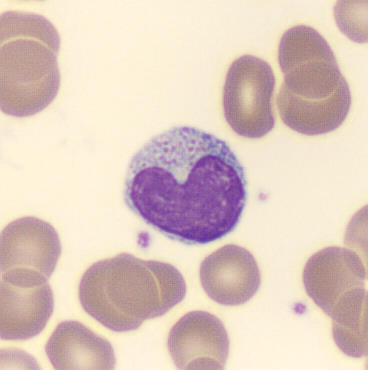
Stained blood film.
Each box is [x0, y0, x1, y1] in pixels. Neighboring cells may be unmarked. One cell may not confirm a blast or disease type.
Large granular lymphocyte: [123, 122, 250, 248]